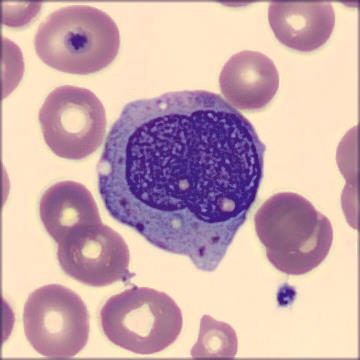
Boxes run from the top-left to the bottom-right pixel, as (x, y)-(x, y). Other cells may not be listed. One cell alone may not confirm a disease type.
Peripheral blood smear.
(94, 86)-(269, 271): acute promyelocytic leukemia (AML-M3) cell